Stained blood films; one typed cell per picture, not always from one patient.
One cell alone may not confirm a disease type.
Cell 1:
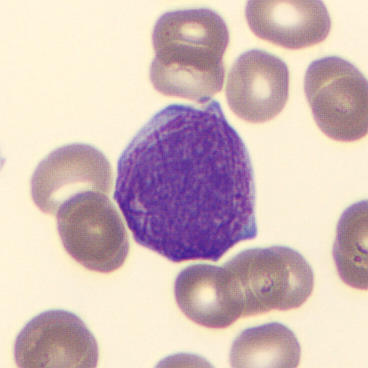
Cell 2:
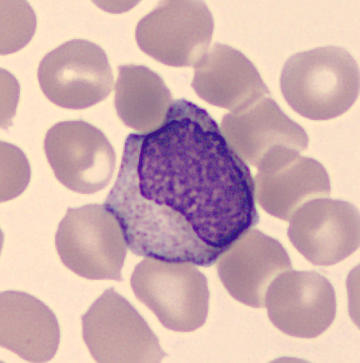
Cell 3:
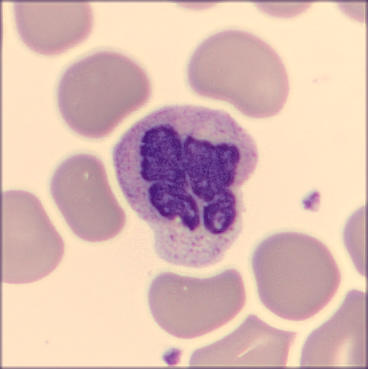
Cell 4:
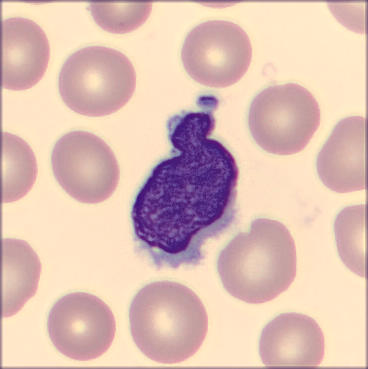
Cell 1: acute promyelocytic leukemia (AML-M3) cell
Cell 2: myelocyte
Cell 3: neutrophil
Cell 4: chronic lymphocytic leukemia cell